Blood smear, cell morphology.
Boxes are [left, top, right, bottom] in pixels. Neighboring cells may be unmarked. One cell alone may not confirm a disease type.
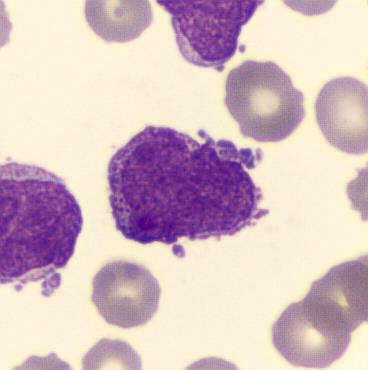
[105, 123, 263, 246]: acute promyelocytic leukemia (AML-M3) cell